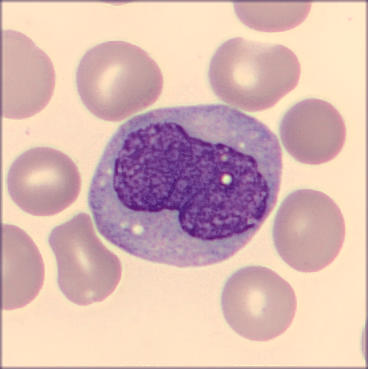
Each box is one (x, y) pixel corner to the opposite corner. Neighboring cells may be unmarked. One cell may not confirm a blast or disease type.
Stained blood film.
Monocyte: (85, 102) to (284, 271)